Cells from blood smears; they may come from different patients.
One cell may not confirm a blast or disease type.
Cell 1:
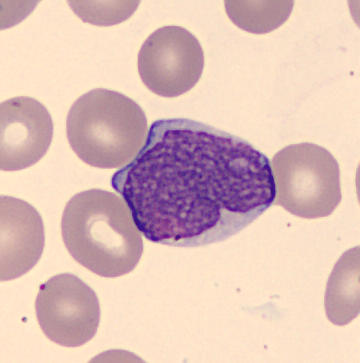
Mantle cell lymphoma cell.
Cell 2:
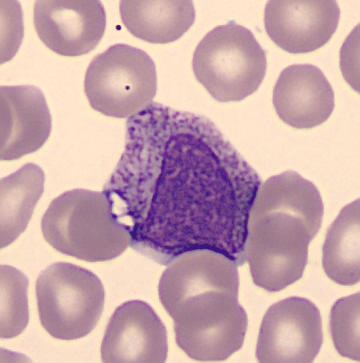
Myelocyte.
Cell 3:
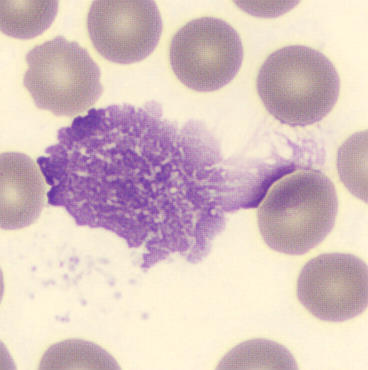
Lysed cell.
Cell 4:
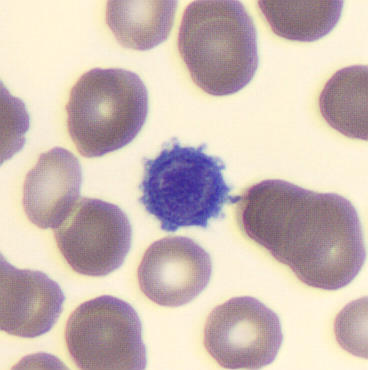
Giant platelet.